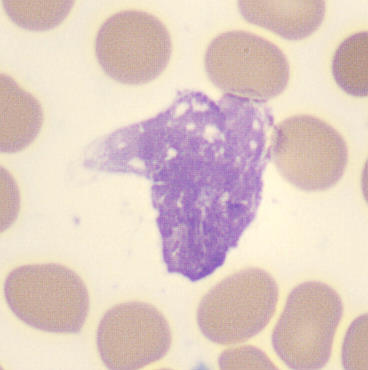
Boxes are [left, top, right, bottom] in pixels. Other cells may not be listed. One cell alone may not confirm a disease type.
Stained blood film.
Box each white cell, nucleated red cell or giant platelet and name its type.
Lysed cell: [80, 83, 277, 287]